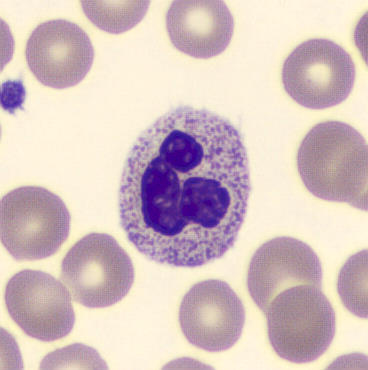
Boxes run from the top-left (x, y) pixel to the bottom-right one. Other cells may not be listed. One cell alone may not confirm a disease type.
Peripheral blood smear.
(114, 105) to (255, 269): neutrophil